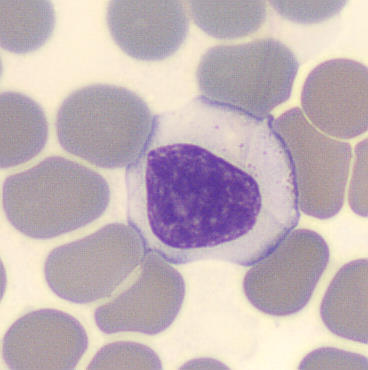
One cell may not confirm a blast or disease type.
Microscope photo of a blood film.
The cell is a large granular lymphocyte.